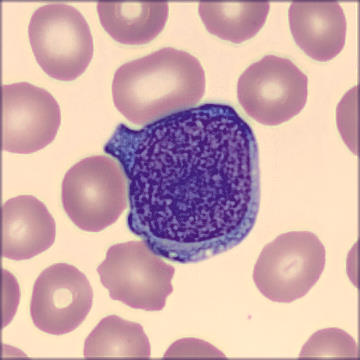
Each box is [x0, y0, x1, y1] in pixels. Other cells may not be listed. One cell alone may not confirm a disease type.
Blood smear, cell morphology.
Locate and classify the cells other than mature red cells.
Lymphoblast: [104, 100, 264, 264]